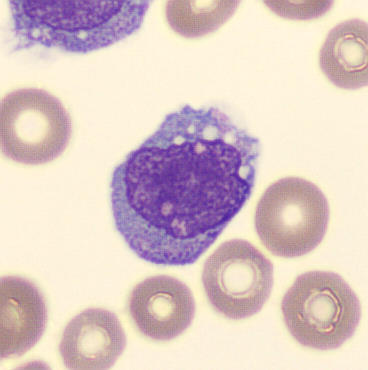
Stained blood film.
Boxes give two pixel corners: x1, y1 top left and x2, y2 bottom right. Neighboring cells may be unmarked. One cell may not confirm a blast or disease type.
x1=2 y1=0 x2=162 y2=60: monoblast
x1=106 y1=103 x2=263 y2=267: monoblast